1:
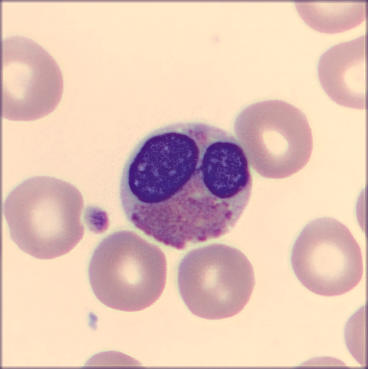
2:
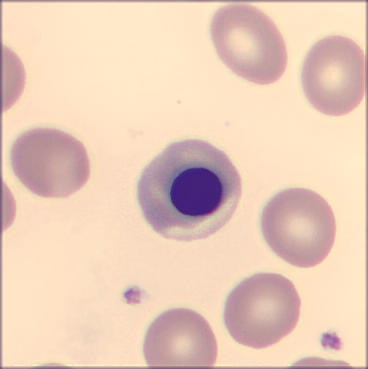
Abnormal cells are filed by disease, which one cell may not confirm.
Cells from blood smears; they may come from different patients.
1: eosinophil
2: erythroblast